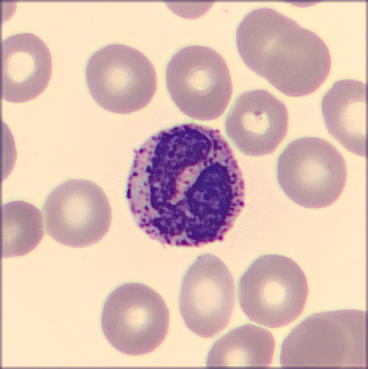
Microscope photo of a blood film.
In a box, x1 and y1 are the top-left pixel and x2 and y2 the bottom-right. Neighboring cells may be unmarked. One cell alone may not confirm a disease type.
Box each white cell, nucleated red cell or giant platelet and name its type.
Basophil: x1=122 y1=116 x2=244 y2=244